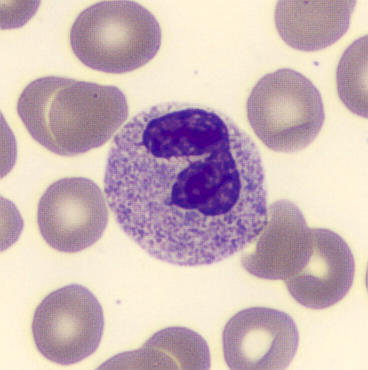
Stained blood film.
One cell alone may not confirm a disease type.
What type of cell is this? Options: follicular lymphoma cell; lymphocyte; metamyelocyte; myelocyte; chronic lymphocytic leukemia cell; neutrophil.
The cell is a neutrophil.